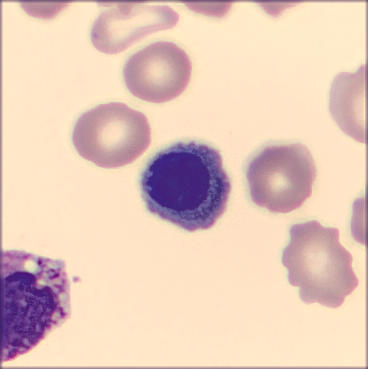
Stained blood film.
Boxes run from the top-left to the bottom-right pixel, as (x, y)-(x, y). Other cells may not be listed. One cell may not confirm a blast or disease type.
Erythroblast: (138, 137)-(232, 232)